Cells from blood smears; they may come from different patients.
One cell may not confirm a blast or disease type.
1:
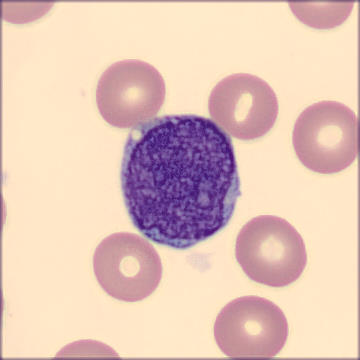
Undifferentiated blast.
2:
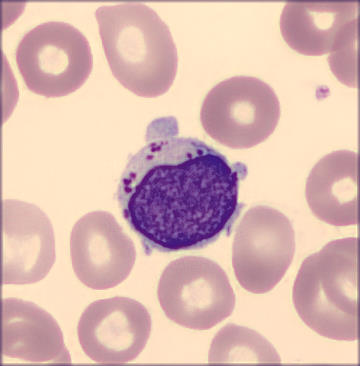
Large granular lymphocyte.
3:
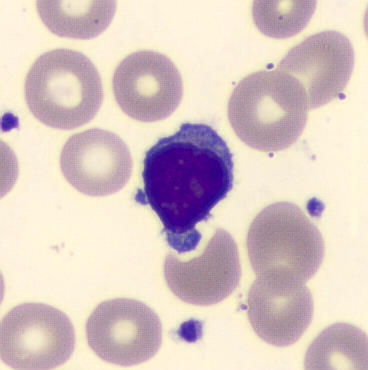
Lymphocyte.
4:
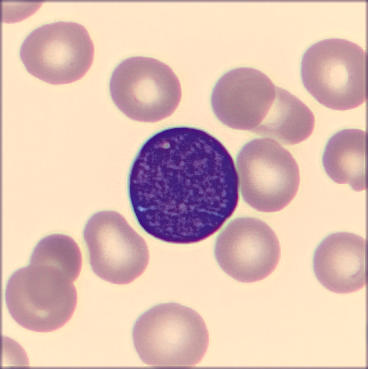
Lymphoblast.